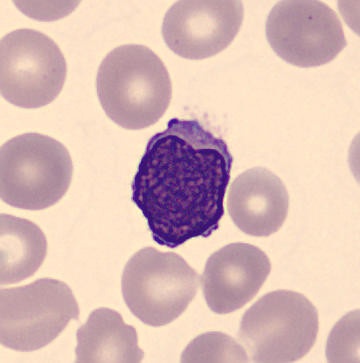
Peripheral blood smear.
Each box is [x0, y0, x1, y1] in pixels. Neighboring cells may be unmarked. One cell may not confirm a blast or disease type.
Sézary cell: [129, 116, 233, 247]